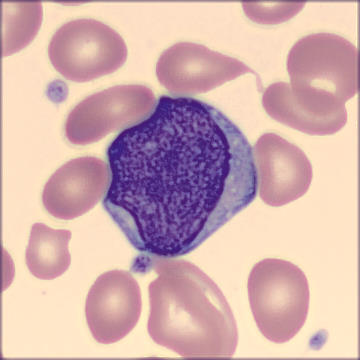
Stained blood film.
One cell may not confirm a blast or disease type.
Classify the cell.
Undifferentiated blast.